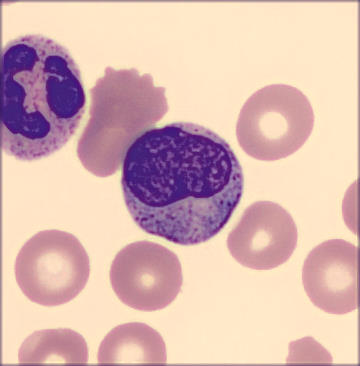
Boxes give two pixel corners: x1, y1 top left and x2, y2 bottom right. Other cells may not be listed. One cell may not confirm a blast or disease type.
Microscope photo of a blood film.
x1=119 y1=120 x2=245 y2=247: metamyelocyte